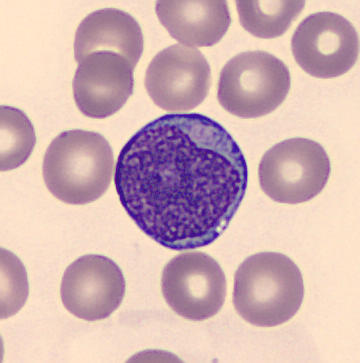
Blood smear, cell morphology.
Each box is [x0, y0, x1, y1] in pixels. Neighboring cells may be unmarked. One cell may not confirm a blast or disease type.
Myeloblast: [112, 112, 250, 252]